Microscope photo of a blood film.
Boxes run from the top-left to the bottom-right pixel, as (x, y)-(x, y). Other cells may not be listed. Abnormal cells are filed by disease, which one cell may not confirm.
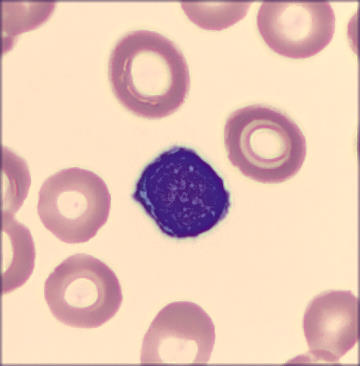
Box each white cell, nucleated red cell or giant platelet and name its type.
Lymphocyte: (131, 142)-(230, 240)